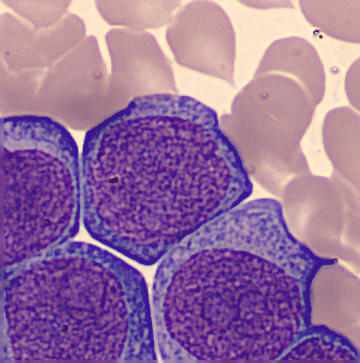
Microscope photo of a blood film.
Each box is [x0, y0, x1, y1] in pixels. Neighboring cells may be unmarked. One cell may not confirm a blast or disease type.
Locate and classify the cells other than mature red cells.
4 cells are marked: monoblast (4).
Monoblast: [0, 93, 81, 268]
Monoblast: [0, 249, 173, 363]
Monoblast: [78, 90, 251, 285]
Monoblast: [142, 199, 338, 363]